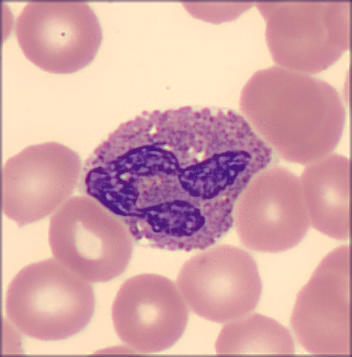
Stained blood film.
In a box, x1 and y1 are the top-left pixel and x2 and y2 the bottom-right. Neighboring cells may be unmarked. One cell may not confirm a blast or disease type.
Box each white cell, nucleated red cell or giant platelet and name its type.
Eosinophil: x1=81 y1=100 x2=273 y2=254